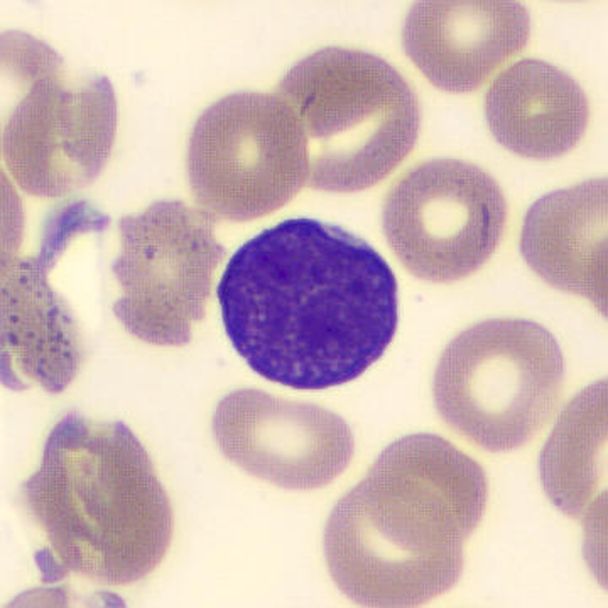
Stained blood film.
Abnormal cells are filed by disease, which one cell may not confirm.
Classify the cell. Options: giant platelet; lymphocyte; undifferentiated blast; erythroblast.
The cell is an undifferentiated blast.